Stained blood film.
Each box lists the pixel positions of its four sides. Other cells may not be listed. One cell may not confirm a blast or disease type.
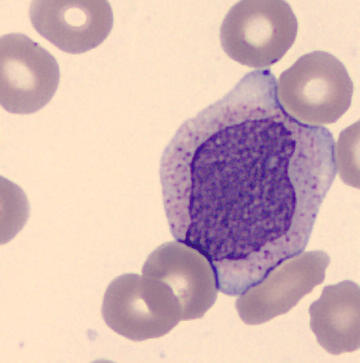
Acute promyelocytic leukemia (AML-M3) cell: left=158, top=69, right=335, bottom=297